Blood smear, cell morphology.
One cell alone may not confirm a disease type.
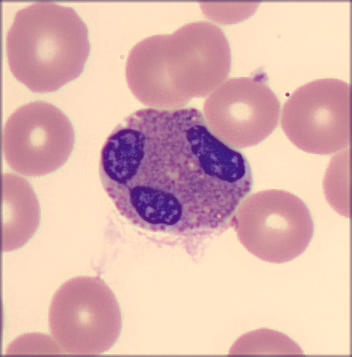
Eosinophil.